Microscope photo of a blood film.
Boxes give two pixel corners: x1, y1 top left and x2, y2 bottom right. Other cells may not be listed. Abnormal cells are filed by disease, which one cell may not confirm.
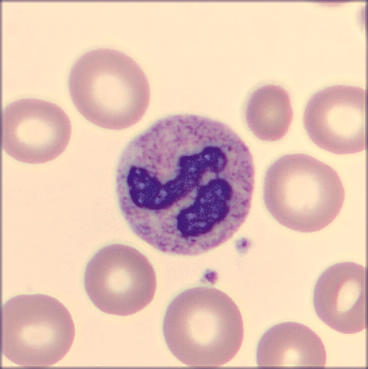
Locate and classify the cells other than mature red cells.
Neutrophil: x1=114 y1=112 x2=257 y2=260